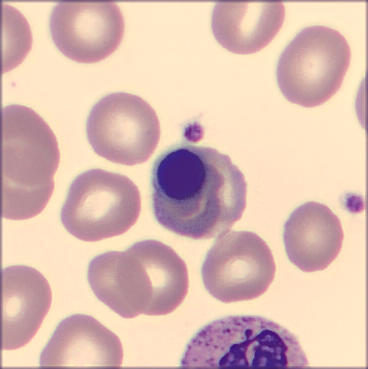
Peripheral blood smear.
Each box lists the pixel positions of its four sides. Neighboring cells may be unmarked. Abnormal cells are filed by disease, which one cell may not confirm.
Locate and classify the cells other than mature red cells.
Erythroblast: left=147, top=141, right=246, bottom=239
Neutrophil: left=153, top=290, right=296, bottom=367